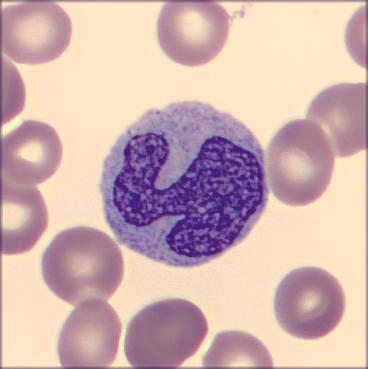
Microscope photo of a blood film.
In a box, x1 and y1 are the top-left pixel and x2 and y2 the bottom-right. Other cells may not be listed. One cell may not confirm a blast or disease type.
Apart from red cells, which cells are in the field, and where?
Monocyte: x1=97 y1=100 x2=268 y2=271